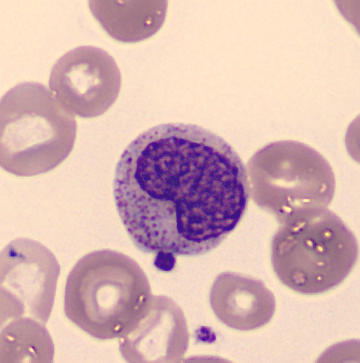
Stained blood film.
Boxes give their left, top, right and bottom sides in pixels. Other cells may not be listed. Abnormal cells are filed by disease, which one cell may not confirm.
Metamyelocyte: left=109, top=120, right=249, bottom=260